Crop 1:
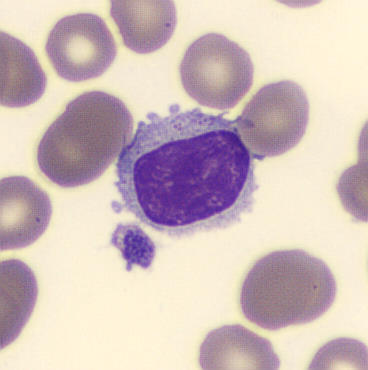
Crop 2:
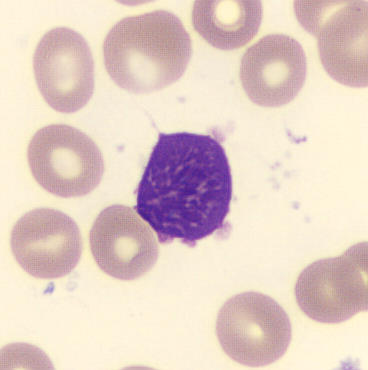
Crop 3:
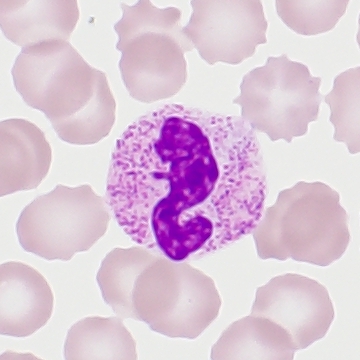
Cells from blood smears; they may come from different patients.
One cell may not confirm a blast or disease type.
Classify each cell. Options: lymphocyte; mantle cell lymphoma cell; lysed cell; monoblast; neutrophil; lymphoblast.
Crop 1: lymphocyte
Crop 2: lysed cell
Crop 3: neutrophil